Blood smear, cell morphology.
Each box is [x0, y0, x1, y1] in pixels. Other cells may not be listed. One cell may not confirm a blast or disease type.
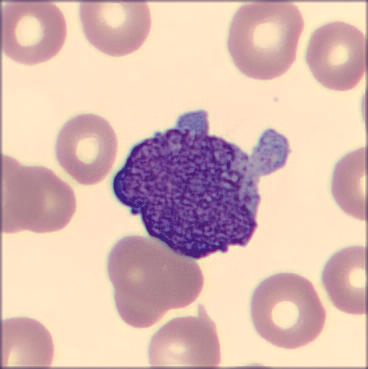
[110, 109, 262, 260]: myeloblast